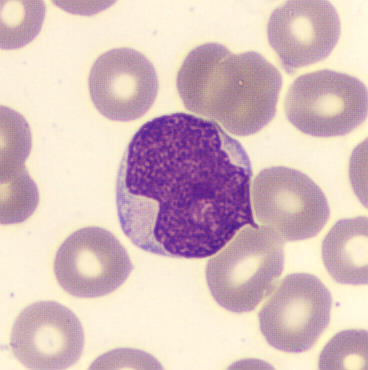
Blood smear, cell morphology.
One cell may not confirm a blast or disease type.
The cell is a myeloblast.